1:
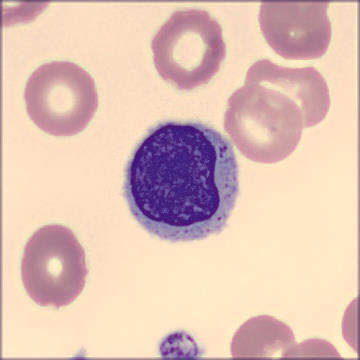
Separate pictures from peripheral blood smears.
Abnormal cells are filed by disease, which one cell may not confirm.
Large granular lymphocyte.
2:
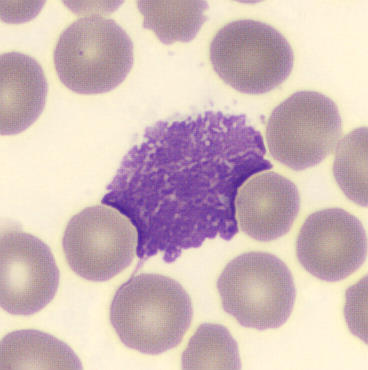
Lysed cell.
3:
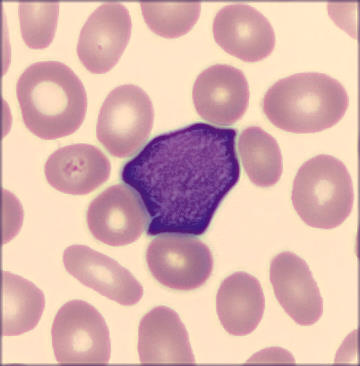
Lymphoblast.